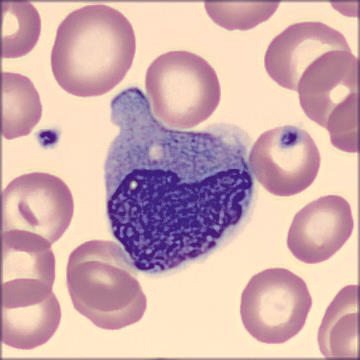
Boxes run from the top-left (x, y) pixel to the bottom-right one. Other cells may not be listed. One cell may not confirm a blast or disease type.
Peripheral blood smear.
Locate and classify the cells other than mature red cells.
Monocyte: (103, 114) to (255, 277)